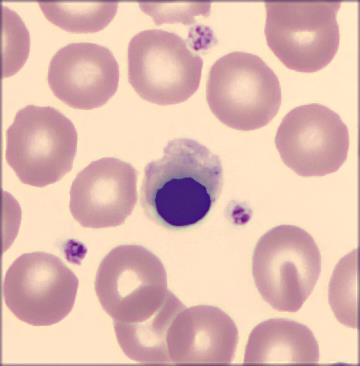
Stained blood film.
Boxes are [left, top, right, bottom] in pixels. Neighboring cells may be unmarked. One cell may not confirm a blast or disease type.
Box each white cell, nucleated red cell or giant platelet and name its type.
Erythroblast: [139, 137, 223, 228]